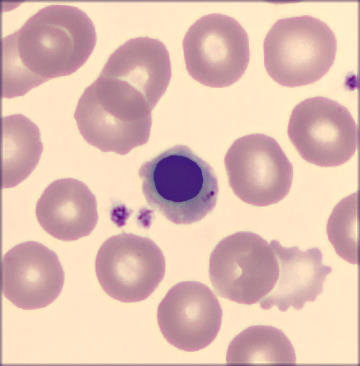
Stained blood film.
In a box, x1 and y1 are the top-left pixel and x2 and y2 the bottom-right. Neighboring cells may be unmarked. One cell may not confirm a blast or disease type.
x1=138 y1=143 x2=220 y2=225: erythroblast